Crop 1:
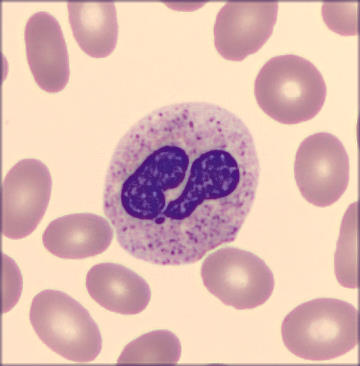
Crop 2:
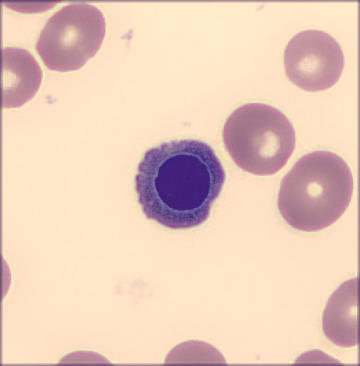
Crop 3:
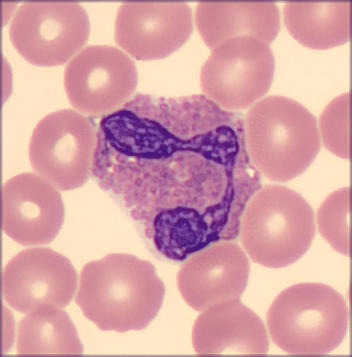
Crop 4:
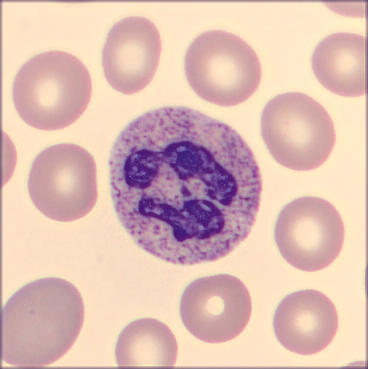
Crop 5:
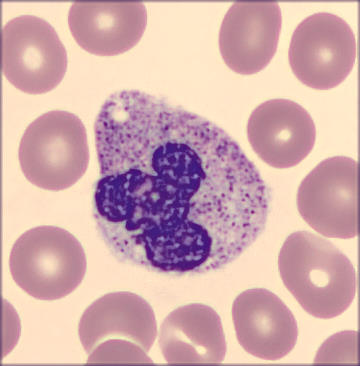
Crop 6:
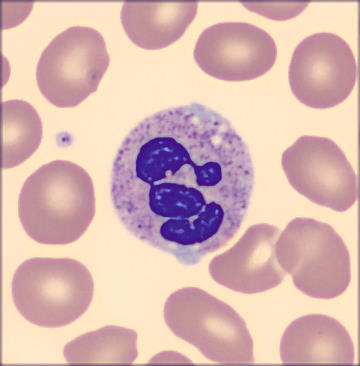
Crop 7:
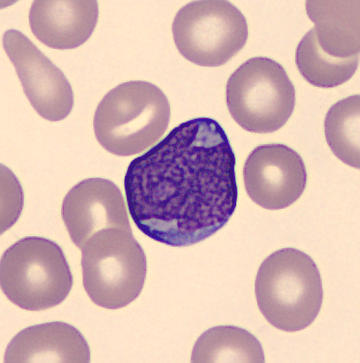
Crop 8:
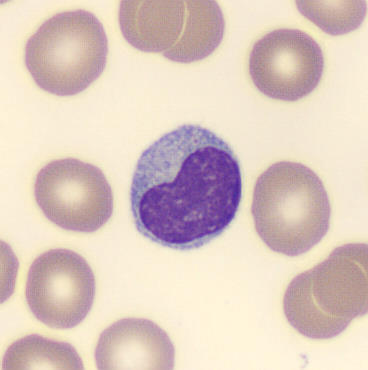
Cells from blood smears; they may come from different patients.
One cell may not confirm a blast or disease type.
Crop 1: neutrophil
Crop 2: erythroblast
Crop 3: eosinophil
Crop 4: neutrophil
Crop 5: neutrophil
Crop 6: neutrophil
Crop 7: lymphoblast
Crop 8: large granular lymphocyte